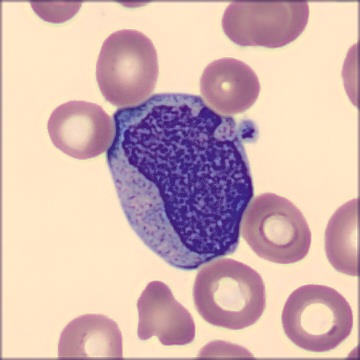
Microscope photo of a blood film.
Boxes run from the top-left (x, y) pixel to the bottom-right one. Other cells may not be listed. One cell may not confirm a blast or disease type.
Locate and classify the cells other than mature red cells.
Acute promyelocytic leukemia (AML-M3) cell: (102, 89) to (255, 271)